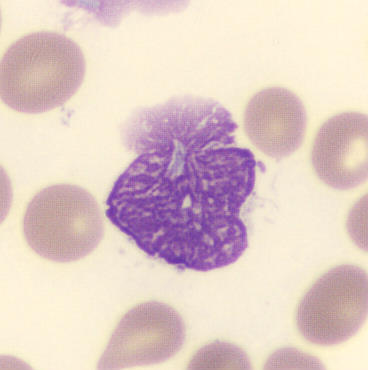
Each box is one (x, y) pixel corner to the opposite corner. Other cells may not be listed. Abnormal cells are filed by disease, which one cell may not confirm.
Blood smear, cell morphology.
(105, 94) to (255, 280): lysed cell